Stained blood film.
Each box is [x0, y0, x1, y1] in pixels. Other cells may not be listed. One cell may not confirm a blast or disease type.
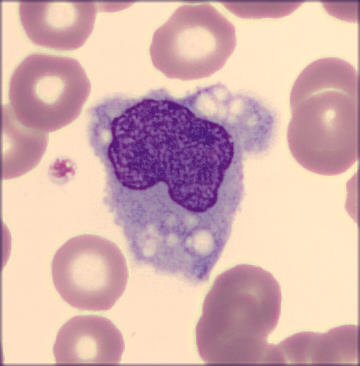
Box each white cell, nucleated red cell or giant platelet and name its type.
Monocyte: [90, 83, 253, 286]